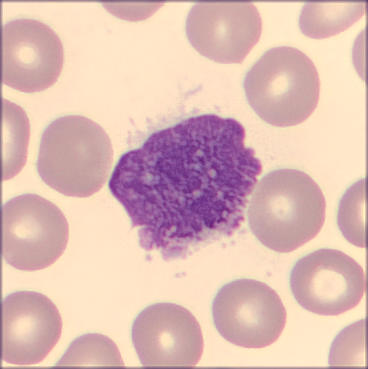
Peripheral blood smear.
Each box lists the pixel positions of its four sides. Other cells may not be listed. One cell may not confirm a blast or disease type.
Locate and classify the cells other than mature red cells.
Lysed cell: left=107, top=112, right=260, bottom=261